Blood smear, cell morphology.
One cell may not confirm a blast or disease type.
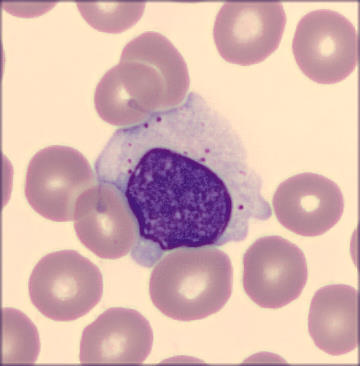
Classified as a large granular lymphocyte.